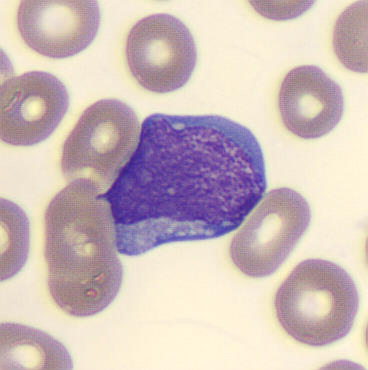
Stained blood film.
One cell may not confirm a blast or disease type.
Cell type: myeloblast.